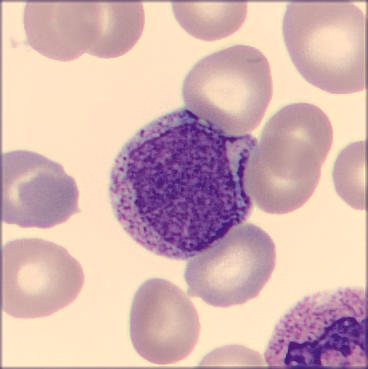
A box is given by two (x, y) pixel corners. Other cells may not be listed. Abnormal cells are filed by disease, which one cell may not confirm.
Microscope photo of a blood film.
(105, 106)-(255, 260): myelocyte